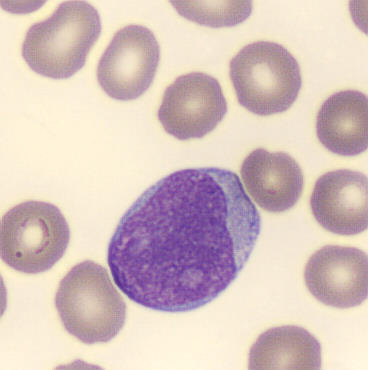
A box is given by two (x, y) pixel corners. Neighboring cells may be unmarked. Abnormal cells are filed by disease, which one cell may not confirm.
Microscope photo of a blood film.
(103, 162)-(262, 316): undifferentiated blast